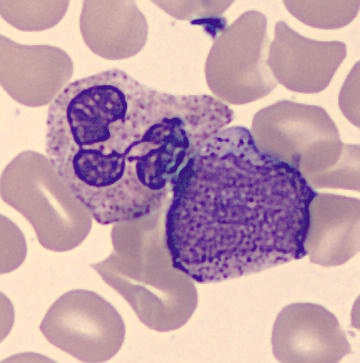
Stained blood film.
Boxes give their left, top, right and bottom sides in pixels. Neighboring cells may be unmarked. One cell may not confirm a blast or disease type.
left=163, top=121, right=314, bottom=283: promyelocyte